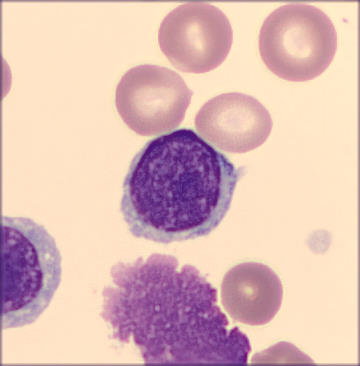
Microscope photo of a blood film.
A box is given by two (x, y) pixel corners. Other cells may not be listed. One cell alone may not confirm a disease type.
(93, 251)-(249, 365): lysed cell
(119, 128)-(238, 246): chronic lymphocytic leukemia cell